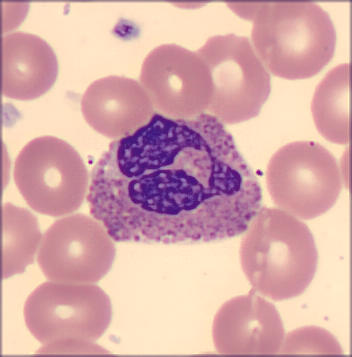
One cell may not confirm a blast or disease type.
Peripheral blood smear.
Eosinophil.